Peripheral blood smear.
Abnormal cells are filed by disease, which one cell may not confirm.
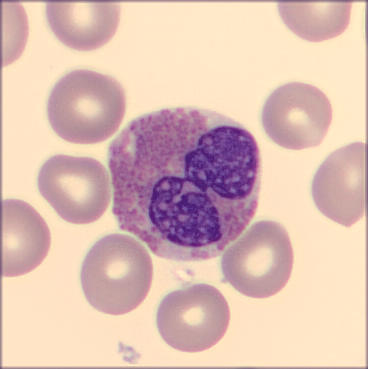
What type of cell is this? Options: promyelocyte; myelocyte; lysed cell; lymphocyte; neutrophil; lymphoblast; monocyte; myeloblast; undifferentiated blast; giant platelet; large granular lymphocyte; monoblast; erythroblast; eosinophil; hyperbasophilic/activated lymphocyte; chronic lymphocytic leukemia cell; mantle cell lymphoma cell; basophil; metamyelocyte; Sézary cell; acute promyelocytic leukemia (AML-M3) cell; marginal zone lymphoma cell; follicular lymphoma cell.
Eosinophil.